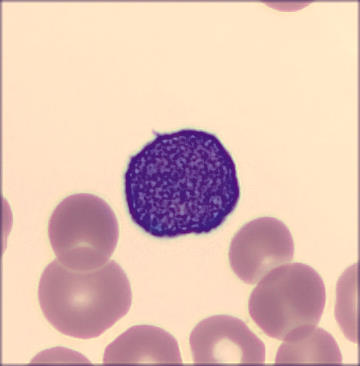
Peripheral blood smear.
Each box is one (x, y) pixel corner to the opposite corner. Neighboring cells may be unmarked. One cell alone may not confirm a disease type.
(122, 127) to (241, 239): lymphoblast